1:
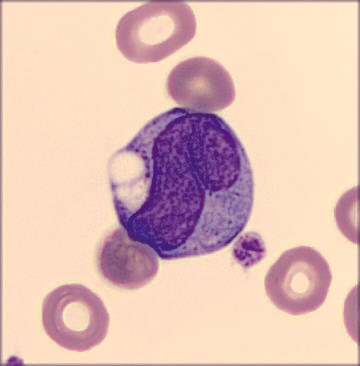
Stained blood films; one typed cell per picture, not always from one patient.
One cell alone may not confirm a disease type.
Monocyte.
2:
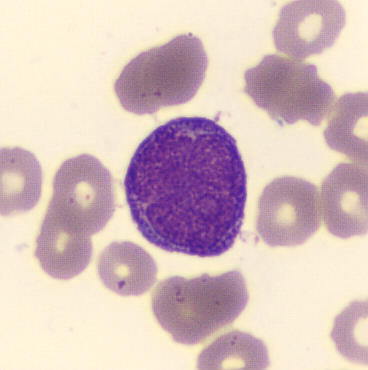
Acute promyelocytic leukemia (AML-M3) cell.
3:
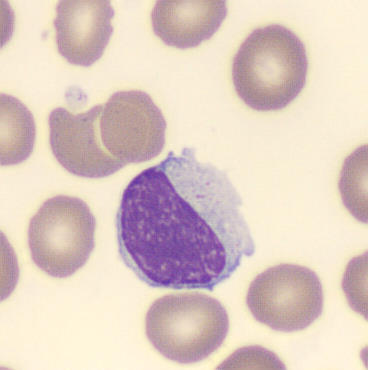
Large granular lymphocyte.
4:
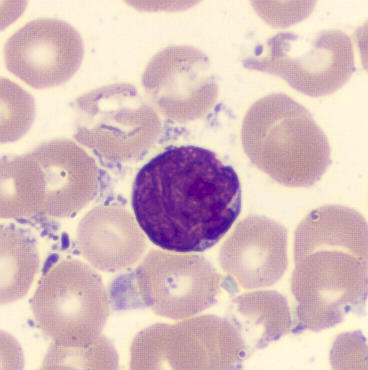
Follicular lymphoma cell.
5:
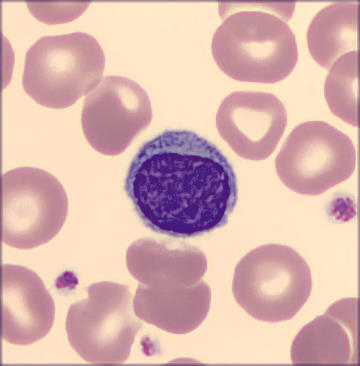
Lymphocyte.
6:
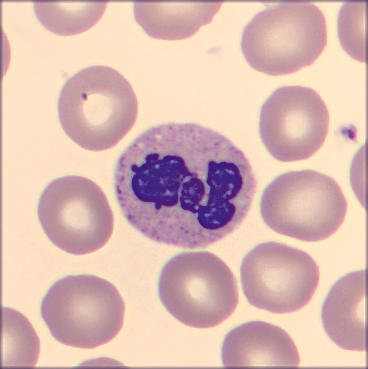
Neutrophil.
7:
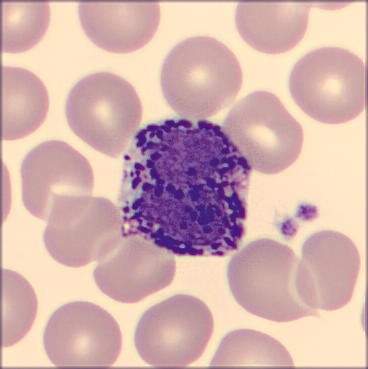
Basophil.
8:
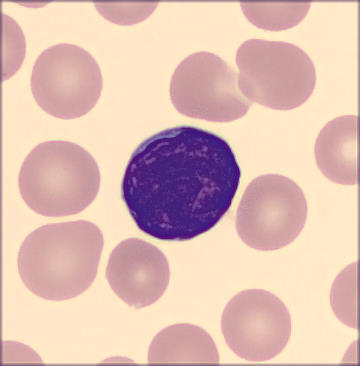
Sézary cell.